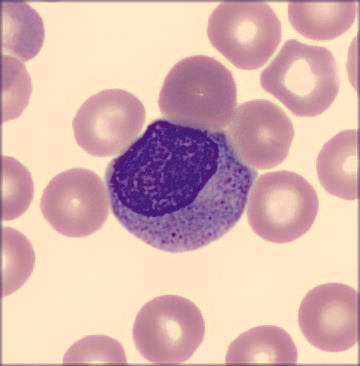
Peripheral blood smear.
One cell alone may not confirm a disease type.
The cell is a myelocyte.